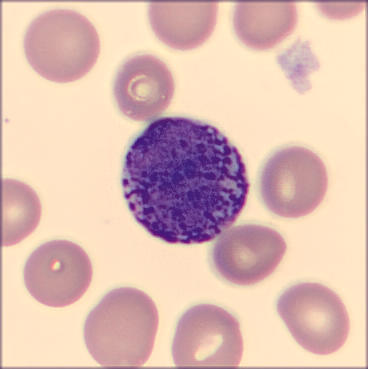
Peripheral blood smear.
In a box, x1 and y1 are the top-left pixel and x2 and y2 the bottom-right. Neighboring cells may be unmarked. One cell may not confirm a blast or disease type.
Basophil: x1=117 y1=114 x2=250 y2=246